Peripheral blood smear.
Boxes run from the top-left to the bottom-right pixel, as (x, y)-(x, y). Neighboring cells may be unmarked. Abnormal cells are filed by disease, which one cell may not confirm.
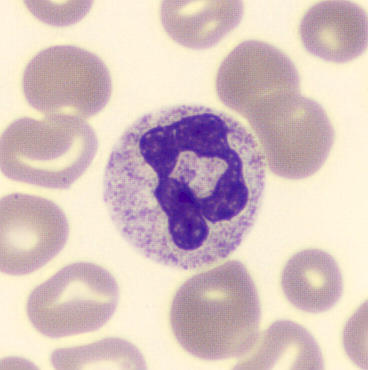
Neutrophil: (100, 101)-(267, 272)